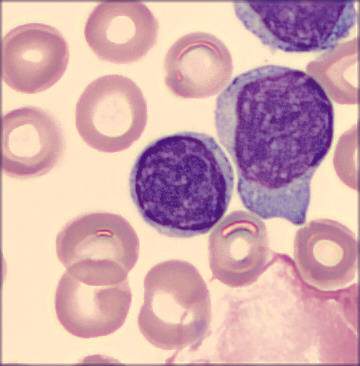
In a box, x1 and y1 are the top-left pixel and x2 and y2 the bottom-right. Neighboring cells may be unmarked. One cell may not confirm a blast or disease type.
Stained blood film.
x1=128 y1=130 x2=234 y2=238: chronic lymphocytic leukemia cell
x1=200 y1=45 x2=335 y2=220: chronic lymphocytic leukemia cell